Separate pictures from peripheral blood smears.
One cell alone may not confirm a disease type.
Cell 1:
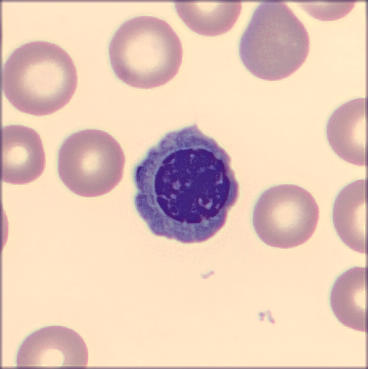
Erythroblast.
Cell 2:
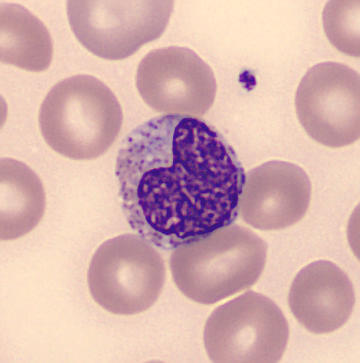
Metamyelocyte.
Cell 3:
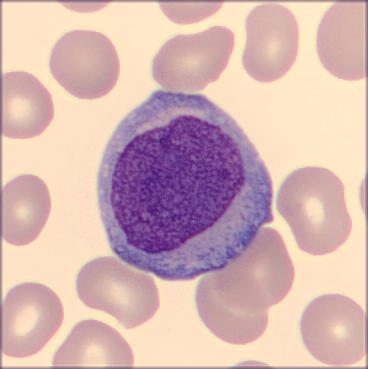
Monoblast.
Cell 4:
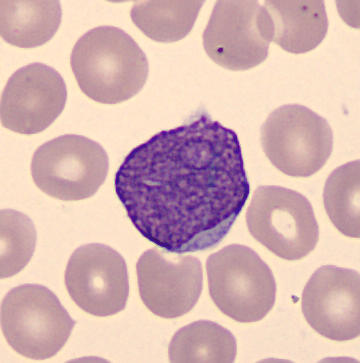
Mantle cell lymphoma cell.